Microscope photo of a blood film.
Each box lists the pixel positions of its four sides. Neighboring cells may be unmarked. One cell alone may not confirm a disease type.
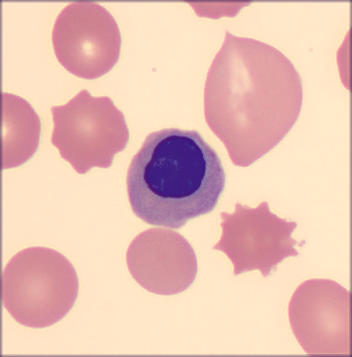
Erythroblast: left=126, top=126, right=224, bottom=227